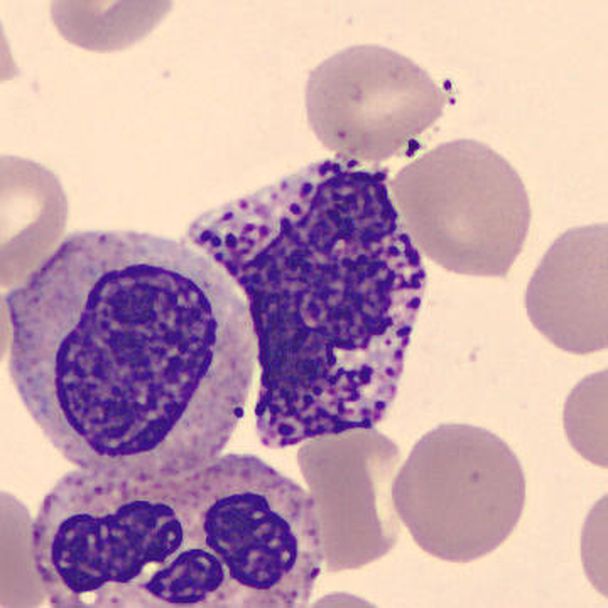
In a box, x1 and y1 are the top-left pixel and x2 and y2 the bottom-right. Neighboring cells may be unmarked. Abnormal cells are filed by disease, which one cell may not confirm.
Microscope photo of a blood film.
x1=20 y1=198 x2=220 y2=450: neutrophil
x1=192 y1=155 x2=430 y2=449: basophil